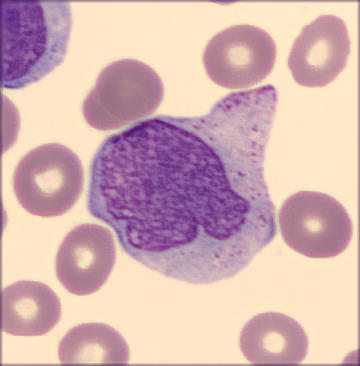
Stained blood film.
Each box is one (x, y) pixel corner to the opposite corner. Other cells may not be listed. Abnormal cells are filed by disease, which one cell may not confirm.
(85, 102) to (274, 288): monocyte